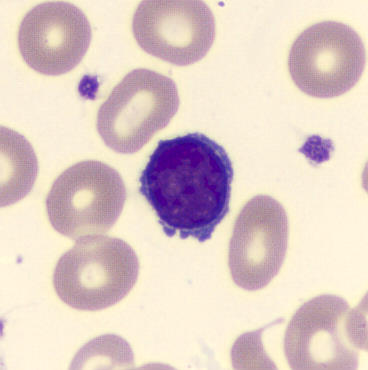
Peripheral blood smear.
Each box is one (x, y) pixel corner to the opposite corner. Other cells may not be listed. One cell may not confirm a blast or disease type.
(139, 130) to (236, 242): lymphocyte